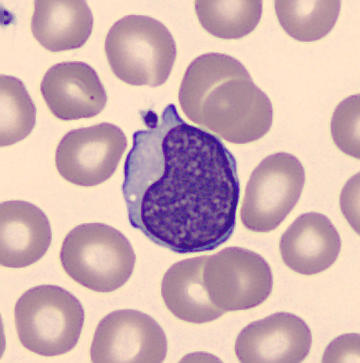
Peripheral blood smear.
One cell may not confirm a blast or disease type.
Classified as a lymphocyte.